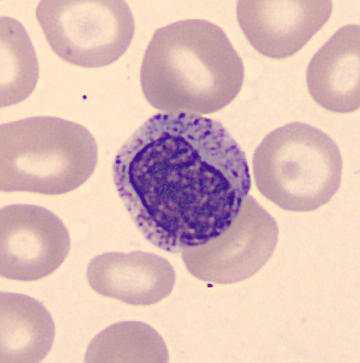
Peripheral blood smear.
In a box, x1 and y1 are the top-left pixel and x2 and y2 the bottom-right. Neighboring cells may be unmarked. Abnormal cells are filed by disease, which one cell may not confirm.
Myelocyte: x1=110 y1=109 x2=253 y2=256